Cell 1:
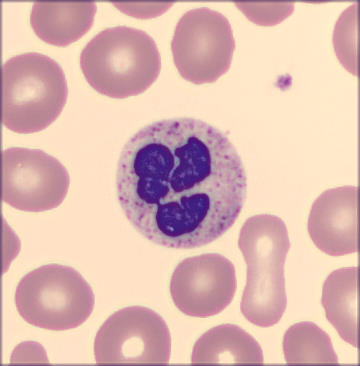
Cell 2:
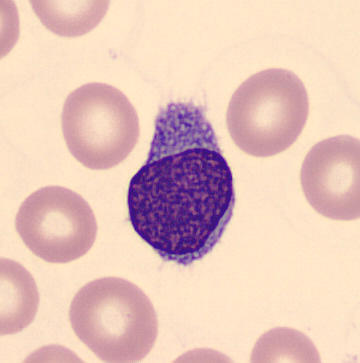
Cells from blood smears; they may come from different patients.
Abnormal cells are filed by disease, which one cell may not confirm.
Cell 1: neutrophil
Cell 2: marginal zone lymphoma cell